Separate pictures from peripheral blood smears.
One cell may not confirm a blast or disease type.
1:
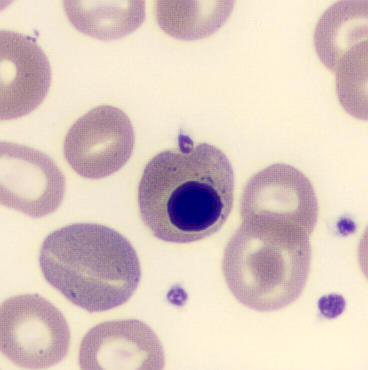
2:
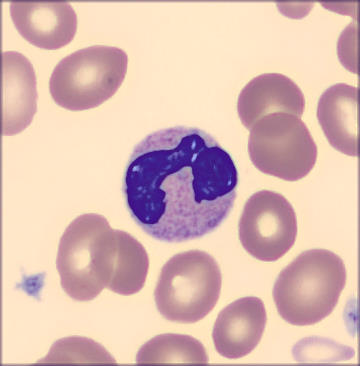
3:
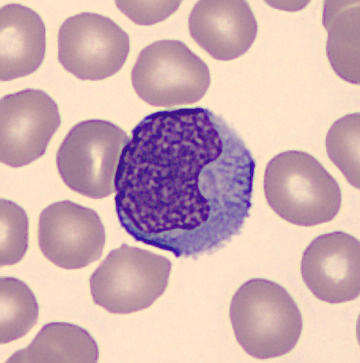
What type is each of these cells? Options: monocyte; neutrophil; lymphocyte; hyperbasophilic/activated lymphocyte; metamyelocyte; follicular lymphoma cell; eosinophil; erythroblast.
1: erythroblast
2: neutrophil
3: hyperbasophilic/activated lymphocyte